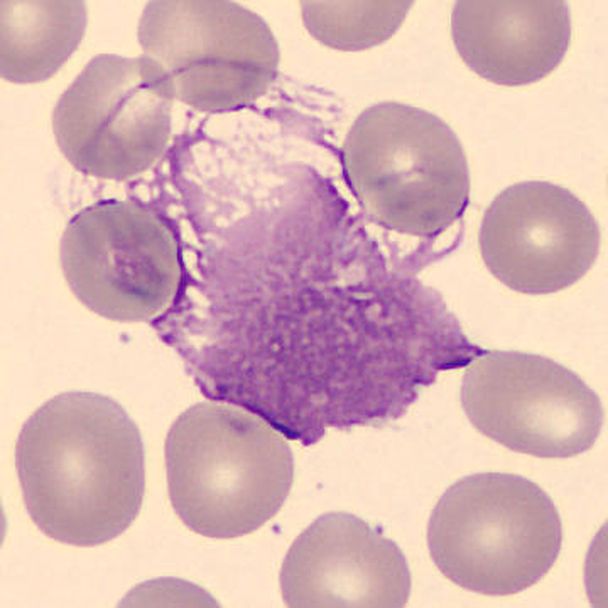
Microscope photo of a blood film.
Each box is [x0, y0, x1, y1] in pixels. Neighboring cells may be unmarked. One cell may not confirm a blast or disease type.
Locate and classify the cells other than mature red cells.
Lysed cell: [69, 68, 463, 444]